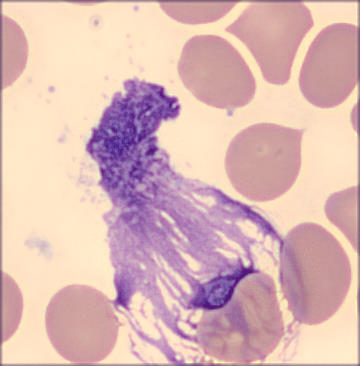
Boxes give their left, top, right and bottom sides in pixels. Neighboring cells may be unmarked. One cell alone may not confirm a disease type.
Blood smear, cell morphology.
Lysed cell: left=60, top=68, right=252, bottom=276